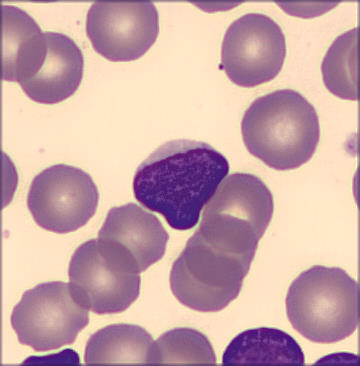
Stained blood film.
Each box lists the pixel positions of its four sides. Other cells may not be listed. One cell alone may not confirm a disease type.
left=131, top=136, right=231, bottom=227: follicular lymphoma cell